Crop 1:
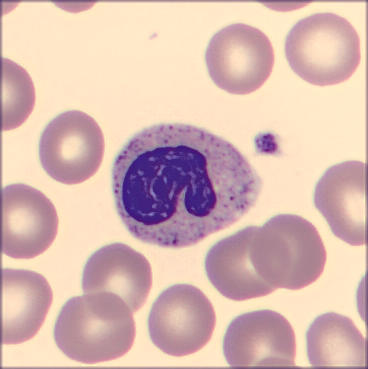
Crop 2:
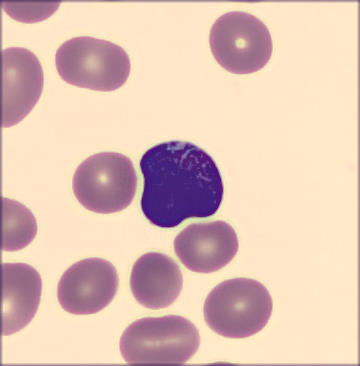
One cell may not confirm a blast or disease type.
Separate pictures from peripheral blood smears.
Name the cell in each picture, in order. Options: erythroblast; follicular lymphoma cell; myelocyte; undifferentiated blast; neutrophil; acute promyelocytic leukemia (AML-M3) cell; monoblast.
Crop 1: neutrophil
Crop 2: follicular lymphoma cell